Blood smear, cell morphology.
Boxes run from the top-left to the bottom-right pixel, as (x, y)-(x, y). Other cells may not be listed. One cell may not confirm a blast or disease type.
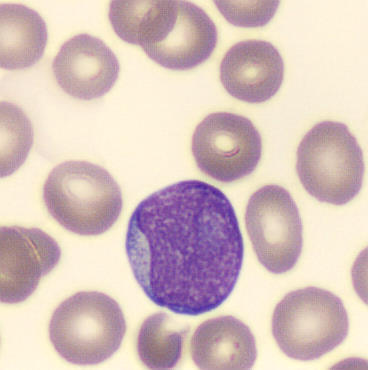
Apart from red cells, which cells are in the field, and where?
Undifferentiated blast: (123, 177)-(247, 316)